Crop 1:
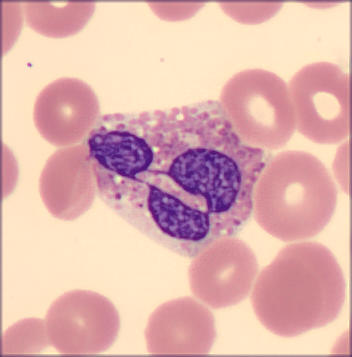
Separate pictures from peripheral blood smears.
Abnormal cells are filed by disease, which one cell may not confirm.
Eosinophil.
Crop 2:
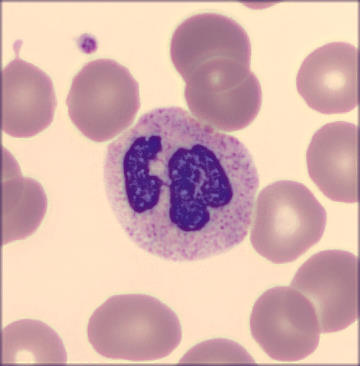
Neutrophil.